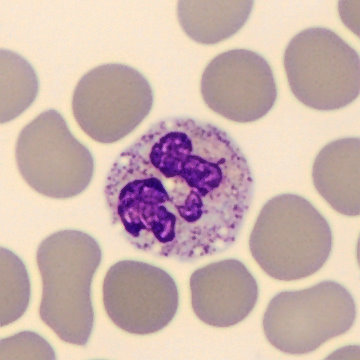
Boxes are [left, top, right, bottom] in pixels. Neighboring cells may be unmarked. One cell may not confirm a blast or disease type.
Stained blood film.
[101, 113, 255, 264]: neutrophil